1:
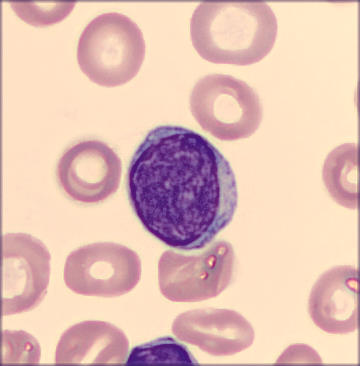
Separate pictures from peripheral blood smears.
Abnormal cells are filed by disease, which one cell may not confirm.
Chronic lymphocytic leukemia cell.
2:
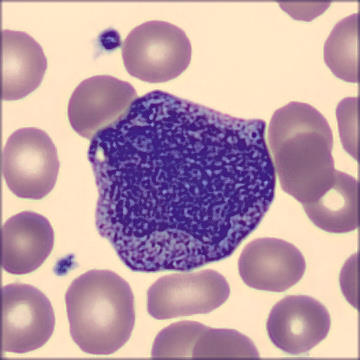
Acute promyelocytic leukemia (AML-M3) cell.
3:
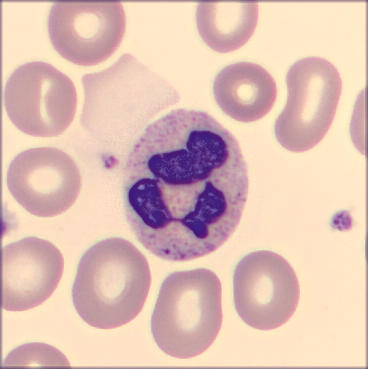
Neutrophil.
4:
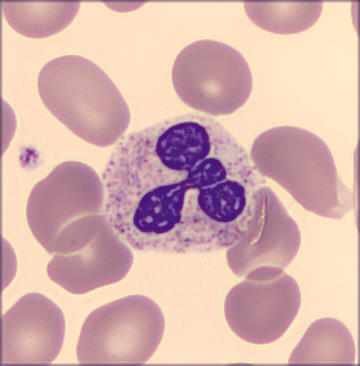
Neutrophil.